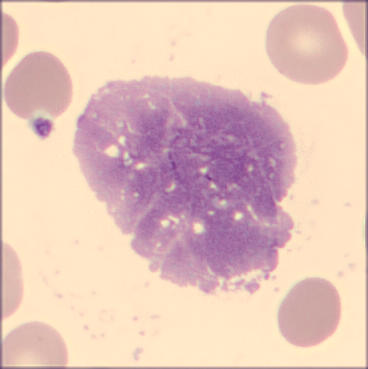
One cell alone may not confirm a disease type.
Microscope photo of a blood film.
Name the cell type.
The cell is a lysed cell.